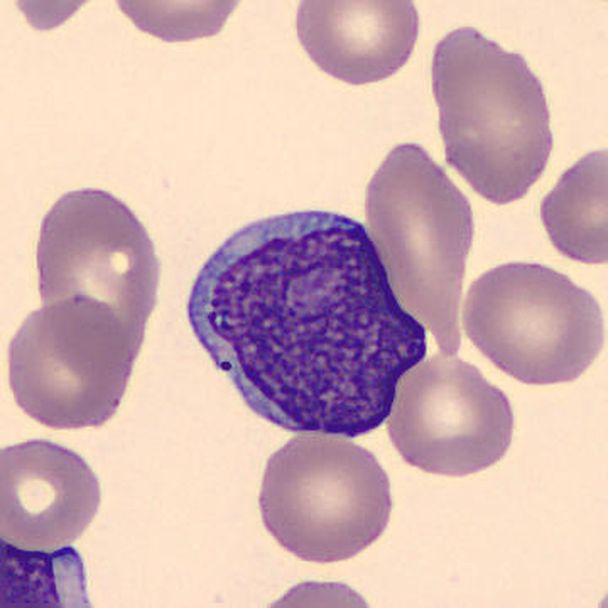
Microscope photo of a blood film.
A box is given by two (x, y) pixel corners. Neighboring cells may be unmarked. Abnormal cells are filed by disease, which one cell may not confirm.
(185, 205)-(423, 437): myeloblast